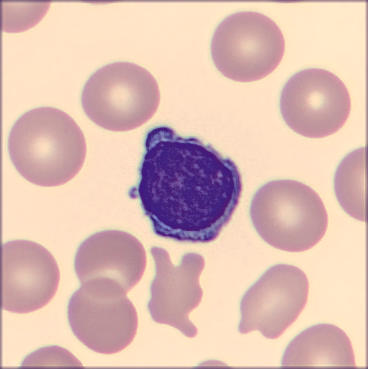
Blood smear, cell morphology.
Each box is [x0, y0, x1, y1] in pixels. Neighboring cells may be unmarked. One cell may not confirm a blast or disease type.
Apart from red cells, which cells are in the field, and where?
Lymphocyte: [134, 123, 243, 245]